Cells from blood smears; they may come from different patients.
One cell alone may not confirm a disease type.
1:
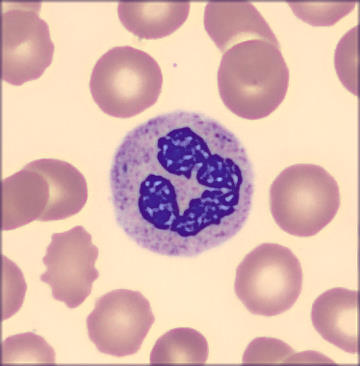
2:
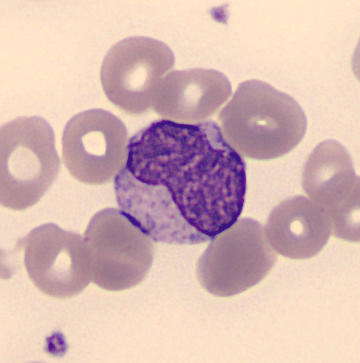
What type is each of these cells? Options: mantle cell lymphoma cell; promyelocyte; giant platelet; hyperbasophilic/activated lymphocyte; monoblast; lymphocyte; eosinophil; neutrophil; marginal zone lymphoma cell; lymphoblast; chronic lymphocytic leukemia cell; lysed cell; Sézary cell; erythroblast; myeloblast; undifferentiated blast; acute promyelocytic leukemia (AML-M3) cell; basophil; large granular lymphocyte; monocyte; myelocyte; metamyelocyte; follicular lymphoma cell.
1: neutrophil
2: metamyelocyte